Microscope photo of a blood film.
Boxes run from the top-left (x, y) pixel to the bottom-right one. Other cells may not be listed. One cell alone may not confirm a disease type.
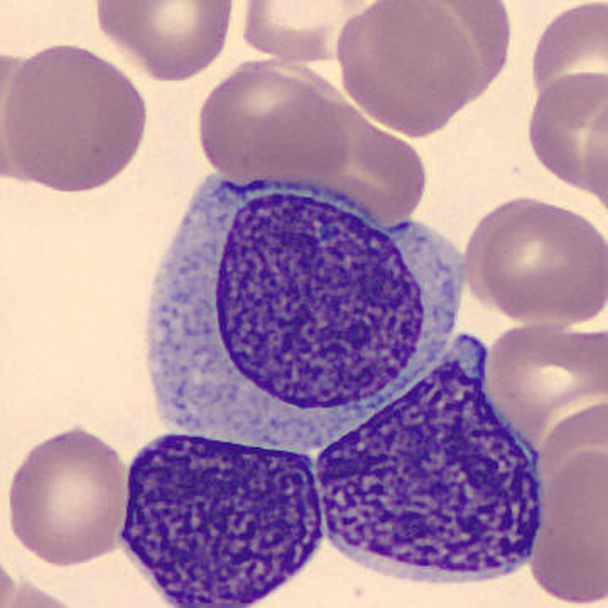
Monoblast: (146, 170) to (463, 454)
Undifferentiated blast: (336, 344) to (548, 584)